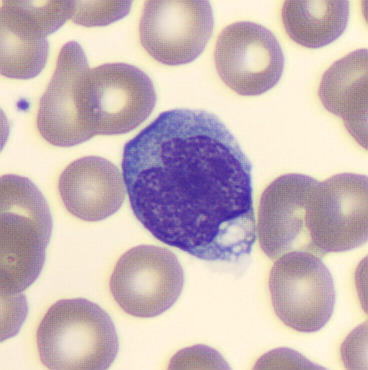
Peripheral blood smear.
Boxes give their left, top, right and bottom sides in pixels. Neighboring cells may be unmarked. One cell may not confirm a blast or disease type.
Hyperbasophilic/activated lymphocyte: left=119, top=105, right=257, bottom=273